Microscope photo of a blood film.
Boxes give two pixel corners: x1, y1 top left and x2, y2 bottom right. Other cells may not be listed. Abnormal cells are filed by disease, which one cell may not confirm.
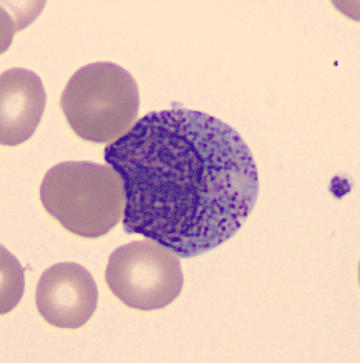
x1=103 y1=102 x2=260 y2=257: myelocyte